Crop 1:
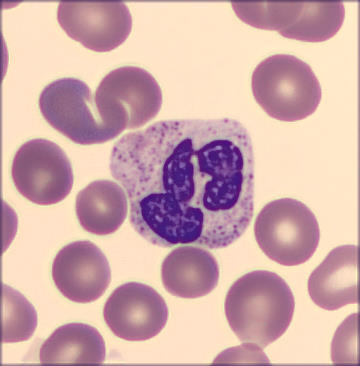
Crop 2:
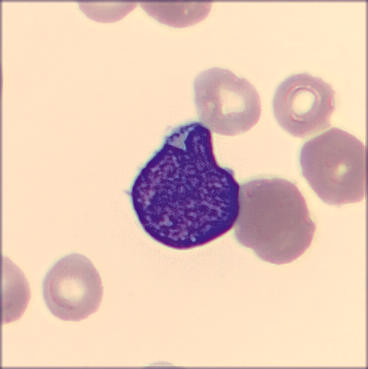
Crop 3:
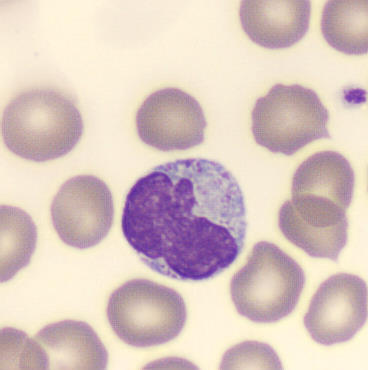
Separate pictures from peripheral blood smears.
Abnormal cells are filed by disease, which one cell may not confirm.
Crop 1: neutrophil
Crop 2: lymphoblast
Crop 3: large granular lymphocyte